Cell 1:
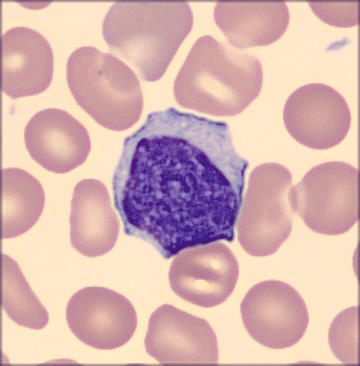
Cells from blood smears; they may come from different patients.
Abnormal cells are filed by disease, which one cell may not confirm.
Chronic lymphocytic leukemia cell.
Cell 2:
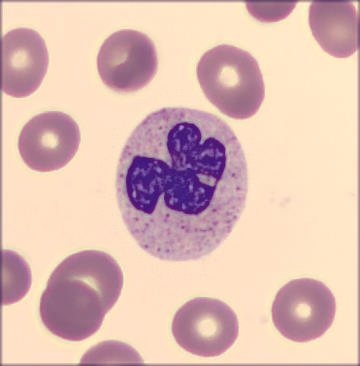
Neutrophil.
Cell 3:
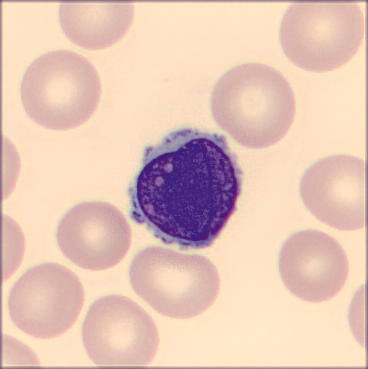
Sézary cell.
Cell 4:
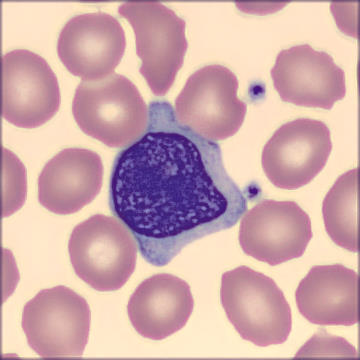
Chronic lymphocytic leukemia cell.
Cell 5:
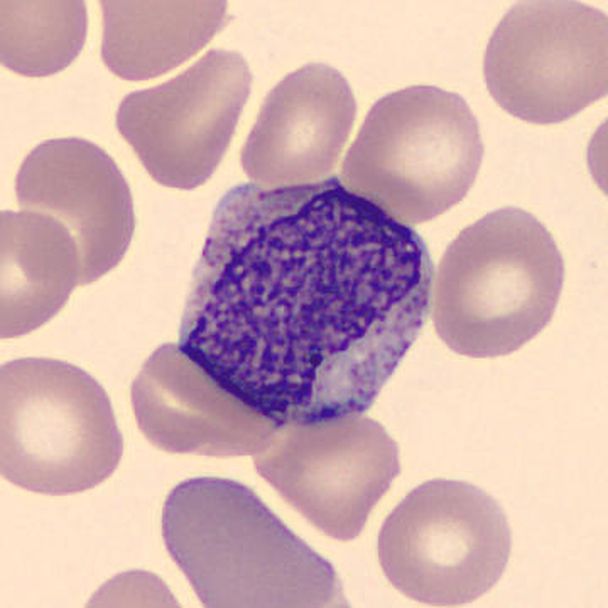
Myelocyte.
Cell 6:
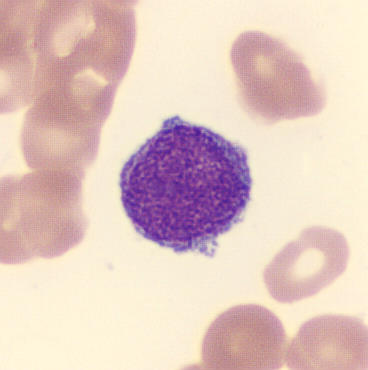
Acute promyelocytic leukemia (AML-M3) cell.